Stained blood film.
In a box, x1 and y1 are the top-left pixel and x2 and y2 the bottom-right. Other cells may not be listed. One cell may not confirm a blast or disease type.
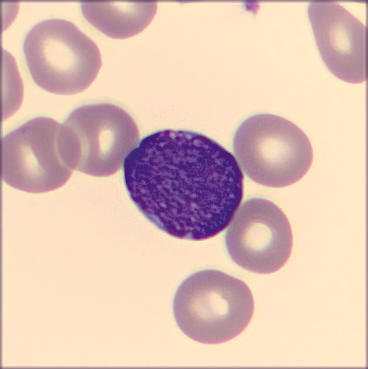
Lymphoblast: x1=124 y1=126 x2=244 y2=242